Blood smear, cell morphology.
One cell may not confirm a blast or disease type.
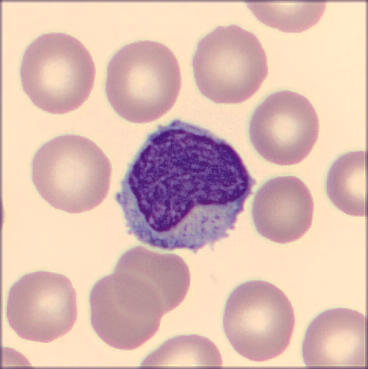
Classified as a lymphocyte.